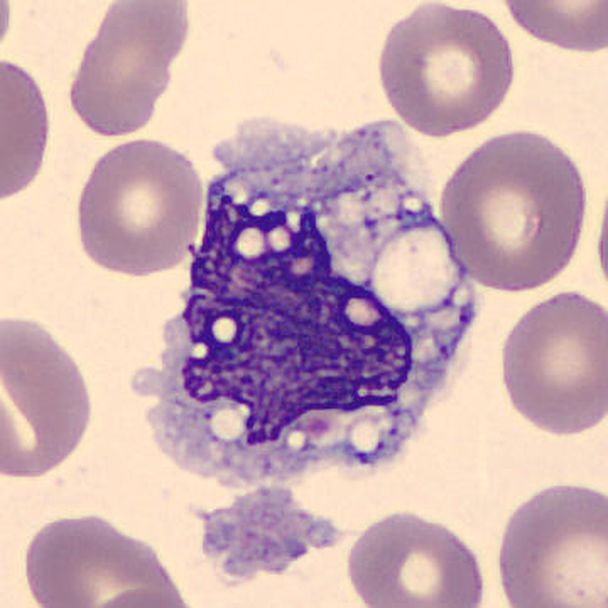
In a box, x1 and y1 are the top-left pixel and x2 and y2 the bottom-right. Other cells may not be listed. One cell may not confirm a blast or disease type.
Stained blood film.
x1=154 y1=113 x2=473 y2=485: monocyte